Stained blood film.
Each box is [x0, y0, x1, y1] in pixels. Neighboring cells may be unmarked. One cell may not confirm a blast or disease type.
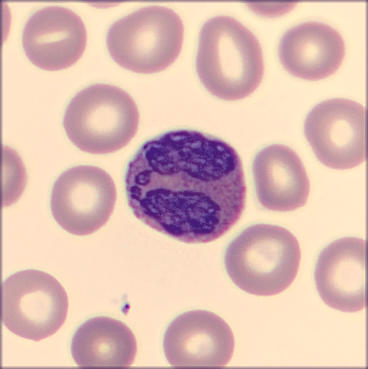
Eosinophil: [122, 125, 247, 245]